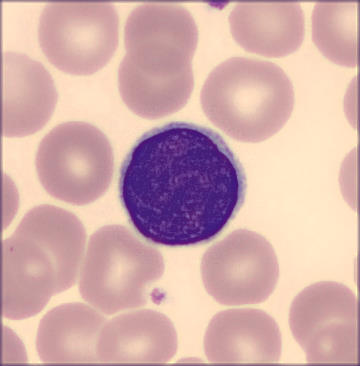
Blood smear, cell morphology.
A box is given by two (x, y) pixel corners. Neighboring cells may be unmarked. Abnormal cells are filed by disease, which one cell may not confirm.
Sézary cell: (118, 120)-(246, 248)